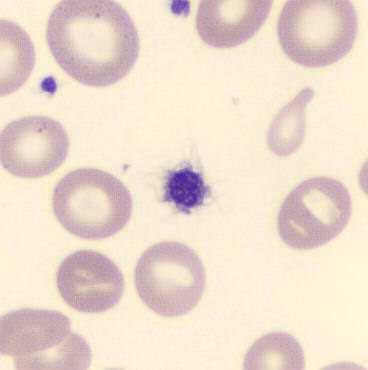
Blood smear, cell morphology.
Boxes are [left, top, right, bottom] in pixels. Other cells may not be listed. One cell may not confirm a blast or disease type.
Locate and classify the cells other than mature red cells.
Giant platelet: [159, 163, 212, 215]